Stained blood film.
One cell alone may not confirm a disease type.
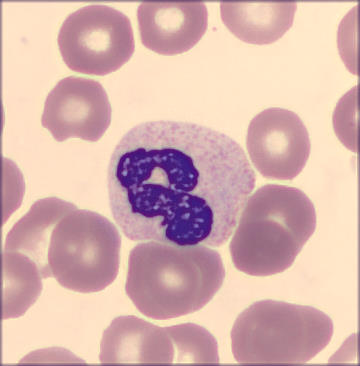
This is a neutrophil.